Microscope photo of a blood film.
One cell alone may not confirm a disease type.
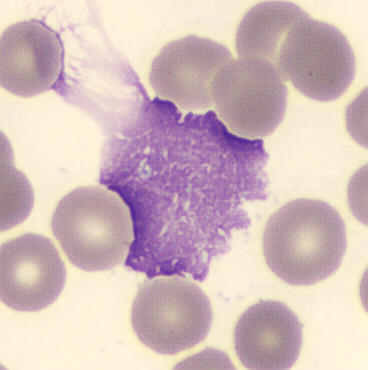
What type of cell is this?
This is a lysed cell.